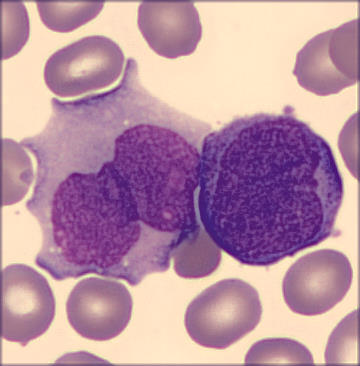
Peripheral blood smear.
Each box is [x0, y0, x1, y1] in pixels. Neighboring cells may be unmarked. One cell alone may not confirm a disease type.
Acute promyelocytic leukemia (AML-M3) cell: [29, 82, 201, 286]
Acute promyelocytic leukemia (AML-M3) cell: [193, 111, 343, 265]